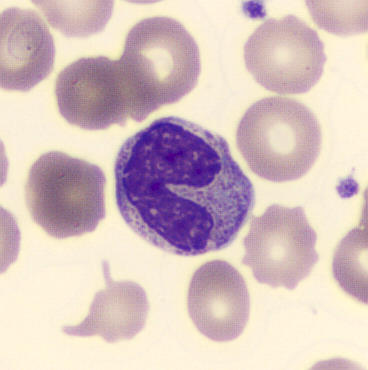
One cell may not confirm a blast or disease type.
Microscope photo of a blood film.
Cell type: metamyelocyte.